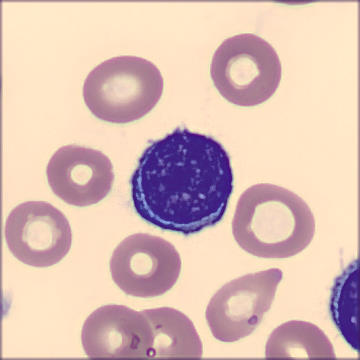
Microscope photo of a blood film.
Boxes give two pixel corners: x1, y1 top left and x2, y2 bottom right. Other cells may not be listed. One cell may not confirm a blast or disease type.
Lymphocyte: x1=129 y1=125 x2=235 y2=235